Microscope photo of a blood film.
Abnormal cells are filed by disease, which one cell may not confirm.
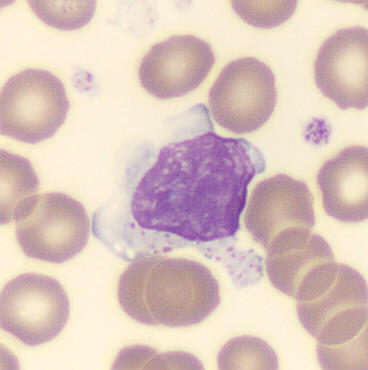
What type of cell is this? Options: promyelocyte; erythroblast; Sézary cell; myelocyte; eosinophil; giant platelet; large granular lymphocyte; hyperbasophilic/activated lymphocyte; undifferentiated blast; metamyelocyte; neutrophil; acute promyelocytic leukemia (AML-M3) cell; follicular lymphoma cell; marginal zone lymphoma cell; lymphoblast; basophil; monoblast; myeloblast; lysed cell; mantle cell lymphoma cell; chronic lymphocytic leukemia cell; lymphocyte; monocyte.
This is a large granular lymphocyte.